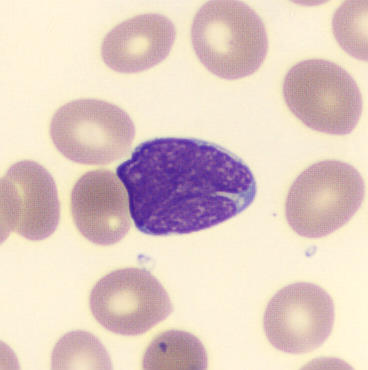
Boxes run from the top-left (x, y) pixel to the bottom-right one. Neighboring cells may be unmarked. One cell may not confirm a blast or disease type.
Microscope photo of a blood film.
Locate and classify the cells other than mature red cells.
Mantle cell lymphoma cell: (116, 132) to (260, 240)